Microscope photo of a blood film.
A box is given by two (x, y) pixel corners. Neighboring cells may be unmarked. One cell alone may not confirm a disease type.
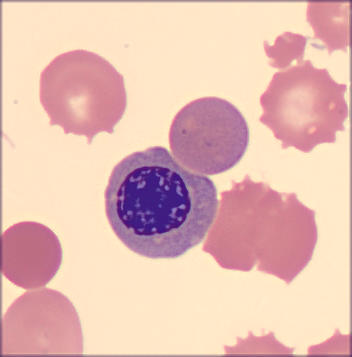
Erythroblast: (104, 145)-(216, 260)